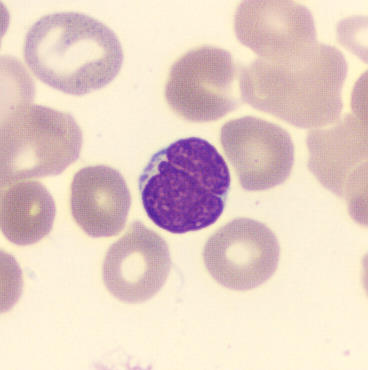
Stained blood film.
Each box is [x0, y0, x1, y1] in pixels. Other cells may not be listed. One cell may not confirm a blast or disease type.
Follicular lymphoma cell: [136, 134, 231, 235]